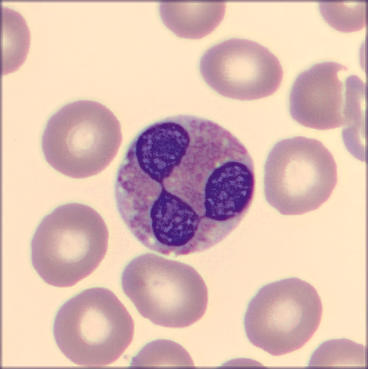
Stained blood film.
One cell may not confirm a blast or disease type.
Eosinophil.